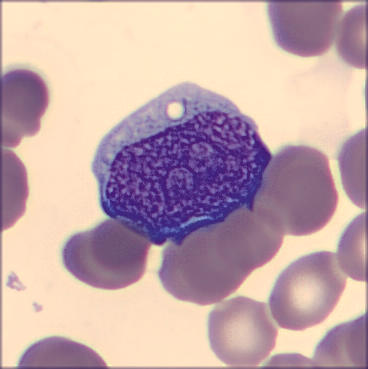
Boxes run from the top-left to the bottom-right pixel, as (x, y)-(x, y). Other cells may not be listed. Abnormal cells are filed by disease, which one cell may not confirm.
Microscope photo of a blood film.
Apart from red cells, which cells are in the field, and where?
Lymphoblast: (91, 82)-(269, 247)